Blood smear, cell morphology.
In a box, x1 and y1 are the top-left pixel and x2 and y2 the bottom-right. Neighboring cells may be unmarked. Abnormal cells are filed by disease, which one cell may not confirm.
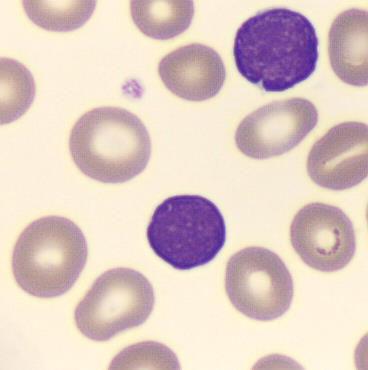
x1=144 y1=190 x2=227 y2=271: follicular lymphoma cell
x1=230 y1=5 x2=321 y2=93: follicular lymphoma cell